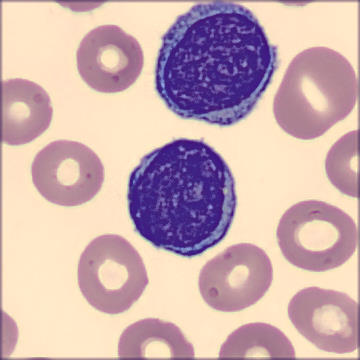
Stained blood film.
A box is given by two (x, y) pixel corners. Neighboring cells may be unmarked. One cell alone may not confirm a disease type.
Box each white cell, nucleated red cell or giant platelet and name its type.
Mantle cell lymphoma cell: (125, 136)-(239, 258)
Mantle cell lymphoma cell: (155, 0)-(277, 127)